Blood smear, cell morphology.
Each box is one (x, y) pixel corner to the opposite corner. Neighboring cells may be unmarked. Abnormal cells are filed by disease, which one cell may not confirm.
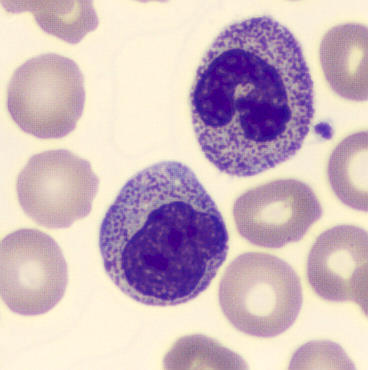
Myelocyte: (95, 159) to (230, 308)
Neutrophil: (160, 3) to (313, 156)